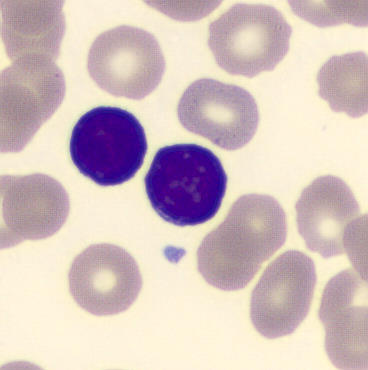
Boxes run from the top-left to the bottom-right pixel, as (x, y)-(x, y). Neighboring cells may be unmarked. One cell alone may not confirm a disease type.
Peripheral blood smear.
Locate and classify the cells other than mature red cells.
Chronic lymphocytic leukemia cell: (66, 103)-(150, 186)
Chronic lymphocytic leukemia cell: (142, 140)-(229, 227)